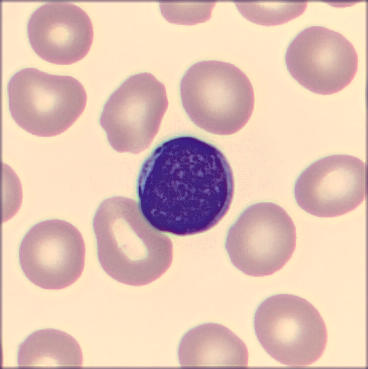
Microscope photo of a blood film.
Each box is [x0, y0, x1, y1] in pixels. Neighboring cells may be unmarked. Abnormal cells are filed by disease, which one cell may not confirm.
Chronic lymphocytic leukemia cell: [135, 134, 234, 237]